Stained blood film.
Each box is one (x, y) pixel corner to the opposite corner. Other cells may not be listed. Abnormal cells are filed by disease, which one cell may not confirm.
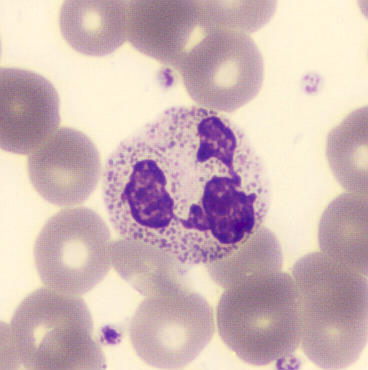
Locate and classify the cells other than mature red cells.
Neutrophil: (101, 105) to (273, 267)